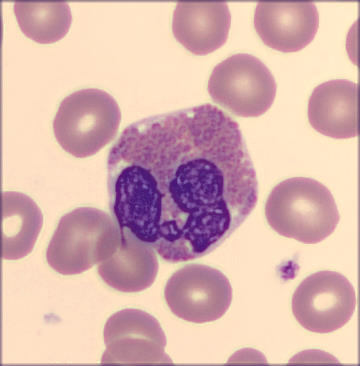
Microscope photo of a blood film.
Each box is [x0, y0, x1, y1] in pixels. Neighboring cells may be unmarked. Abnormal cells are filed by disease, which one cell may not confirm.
[106, 104, 258, 264]: eosinophil